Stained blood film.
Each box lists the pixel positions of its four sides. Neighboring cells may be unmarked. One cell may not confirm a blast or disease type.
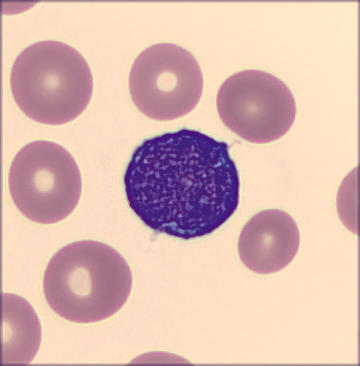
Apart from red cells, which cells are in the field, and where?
Lymphoblast: left=122, top=126, right=241, bottom=239